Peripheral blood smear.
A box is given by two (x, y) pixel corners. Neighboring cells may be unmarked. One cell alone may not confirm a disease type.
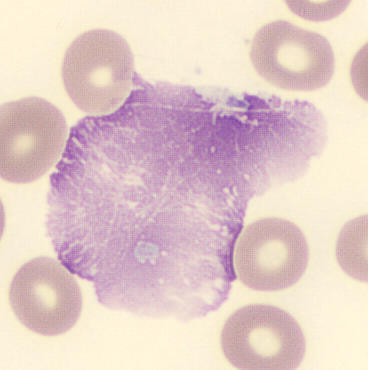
Lysed cell: (44, 75)-(314, 324)